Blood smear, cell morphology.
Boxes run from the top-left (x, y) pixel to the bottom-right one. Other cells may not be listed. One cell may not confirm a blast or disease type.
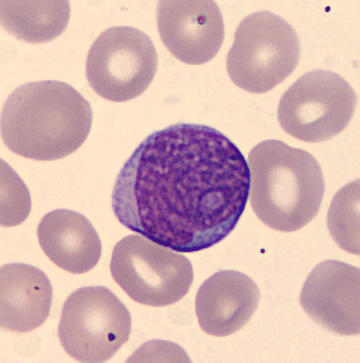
Myeloblast: (109, 120) to (251, 255)